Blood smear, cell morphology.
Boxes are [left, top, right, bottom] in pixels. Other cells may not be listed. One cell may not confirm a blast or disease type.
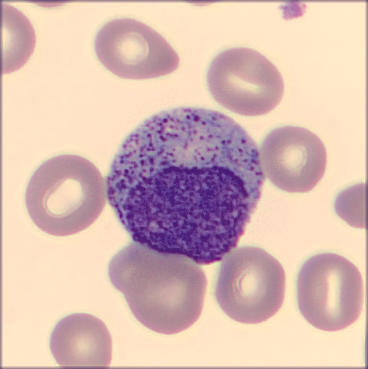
Myelocyte: [104, 106, 264, 266]